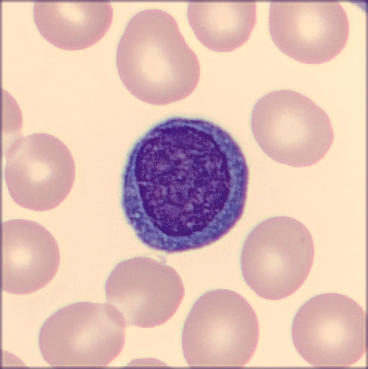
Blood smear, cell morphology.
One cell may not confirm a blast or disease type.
Cell type: hyperbasophilic/activated lymphocyte.